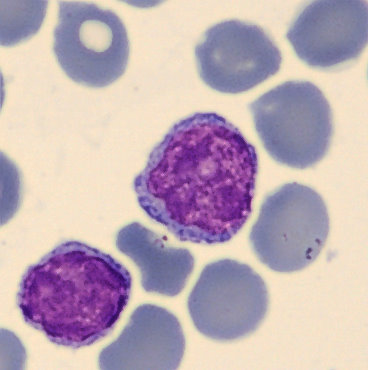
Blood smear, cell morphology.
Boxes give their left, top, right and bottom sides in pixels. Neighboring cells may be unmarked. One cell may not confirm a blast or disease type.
Chronic lymphocytic leukemia cell: left=15, top=237, right=133, bottom=350
Chronic lymphocytic leukemia cell: left=132, top=107, right=260, bottom=246